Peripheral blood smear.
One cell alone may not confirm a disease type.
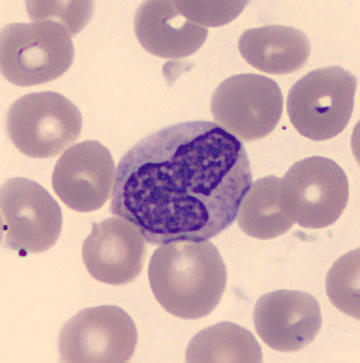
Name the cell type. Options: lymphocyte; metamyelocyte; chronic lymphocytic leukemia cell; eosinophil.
The cell is a metamyelocyte.